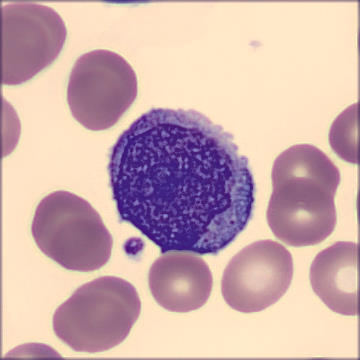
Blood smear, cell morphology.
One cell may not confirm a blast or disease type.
Cell type: acute promyelocytic leukemia (AML-M3) cell.